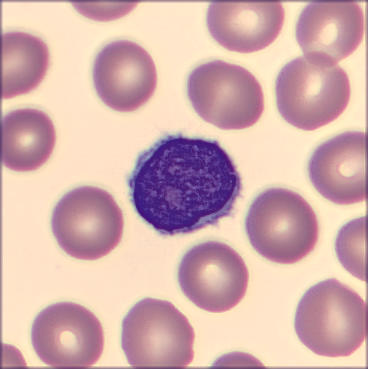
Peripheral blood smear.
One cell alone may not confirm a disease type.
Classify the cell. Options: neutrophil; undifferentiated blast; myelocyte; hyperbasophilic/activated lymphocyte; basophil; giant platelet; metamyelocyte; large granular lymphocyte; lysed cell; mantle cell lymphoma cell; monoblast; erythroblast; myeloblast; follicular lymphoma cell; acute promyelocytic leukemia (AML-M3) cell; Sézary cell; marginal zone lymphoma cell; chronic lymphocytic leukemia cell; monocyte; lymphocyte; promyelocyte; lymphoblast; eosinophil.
Lymphocyte.